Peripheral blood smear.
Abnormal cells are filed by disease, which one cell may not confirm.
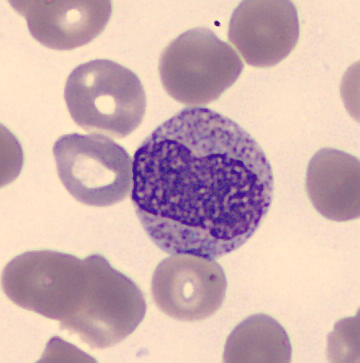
Metamyelocyte.